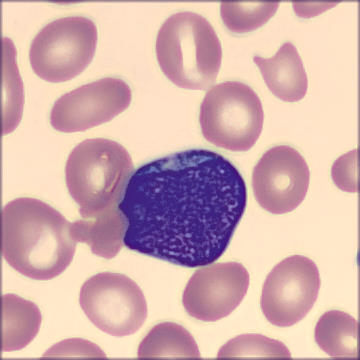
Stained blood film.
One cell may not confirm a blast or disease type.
Undifferentiated blast.